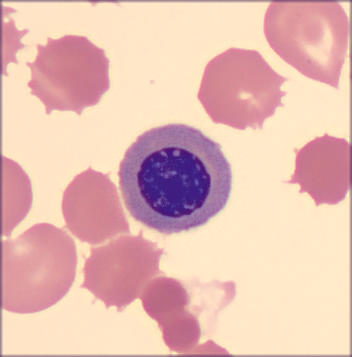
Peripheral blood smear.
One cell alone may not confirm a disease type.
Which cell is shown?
This is an erythroblast.